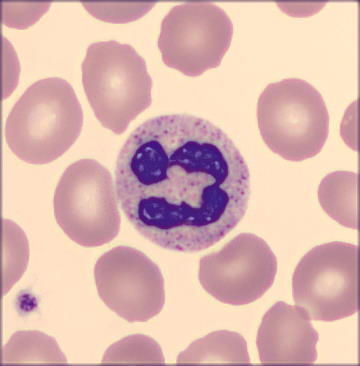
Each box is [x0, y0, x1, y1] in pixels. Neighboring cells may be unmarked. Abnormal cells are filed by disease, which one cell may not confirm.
Peripheral blood smear.
Neutrophil: [113, 112, 252, 255]